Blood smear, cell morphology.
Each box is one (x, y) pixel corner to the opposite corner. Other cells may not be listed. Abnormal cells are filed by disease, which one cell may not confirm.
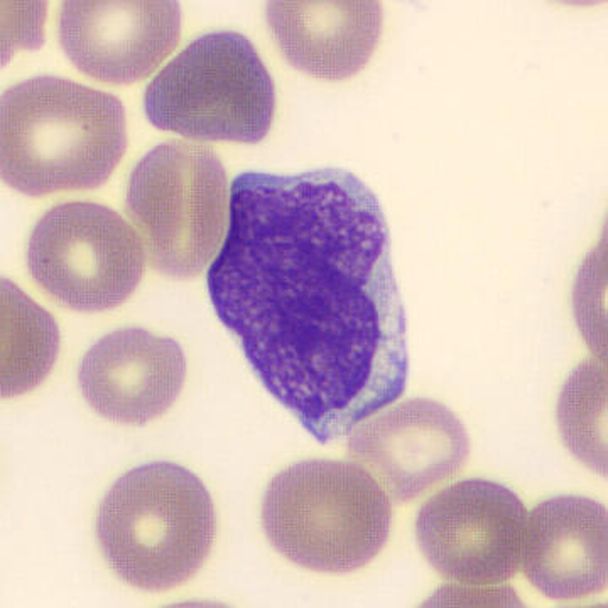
(205, 165) to (415, 443): myeloblast